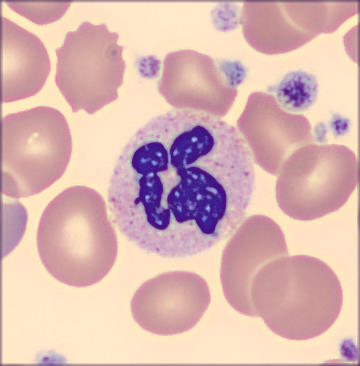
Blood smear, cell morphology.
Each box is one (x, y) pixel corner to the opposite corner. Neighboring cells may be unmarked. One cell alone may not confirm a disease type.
Neutrophil: (107, 108) to (254, 259)